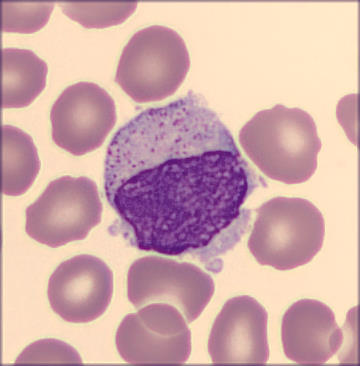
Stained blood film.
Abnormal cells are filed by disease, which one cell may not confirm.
Large granular lymphocyte.